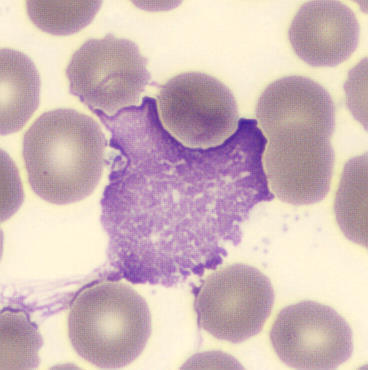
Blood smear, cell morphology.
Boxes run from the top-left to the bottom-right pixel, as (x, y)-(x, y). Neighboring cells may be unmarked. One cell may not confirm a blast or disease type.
(95, 90)-(266, 289): lysed cell